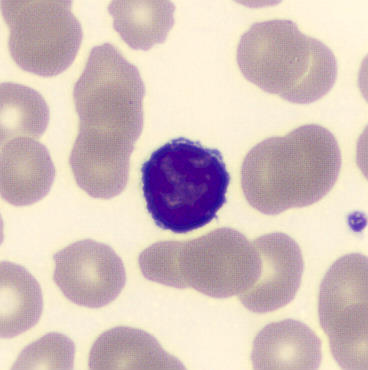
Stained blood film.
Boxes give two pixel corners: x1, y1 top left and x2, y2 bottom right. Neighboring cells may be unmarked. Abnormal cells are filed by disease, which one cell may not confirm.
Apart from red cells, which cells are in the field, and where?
Chronic lymphocytic leukemia cell: x1=140 y1=134 x2=231 y2=233